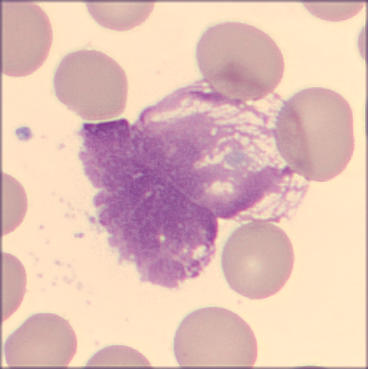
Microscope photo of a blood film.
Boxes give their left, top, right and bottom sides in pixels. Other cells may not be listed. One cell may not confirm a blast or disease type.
left=88, top=79, right=309, bottom=290: lysed cell